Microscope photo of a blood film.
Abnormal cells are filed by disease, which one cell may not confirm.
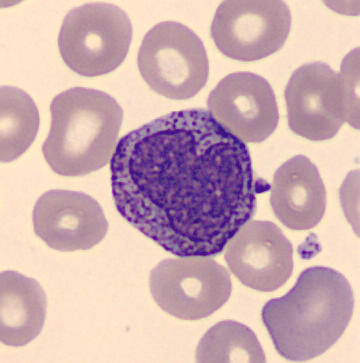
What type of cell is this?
Metamyelocyte.